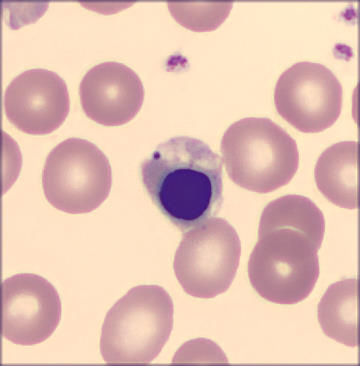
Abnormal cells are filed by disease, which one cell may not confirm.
Microscope photo of a blood film.
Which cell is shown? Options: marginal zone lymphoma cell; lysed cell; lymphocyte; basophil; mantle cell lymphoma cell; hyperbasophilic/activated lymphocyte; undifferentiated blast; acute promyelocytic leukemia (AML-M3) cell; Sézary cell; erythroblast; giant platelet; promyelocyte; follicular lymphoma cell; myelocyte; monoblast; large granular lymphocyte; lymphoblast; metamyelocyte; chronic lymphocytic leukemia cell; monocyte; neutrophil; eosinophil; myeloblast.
This is an erythroblast.